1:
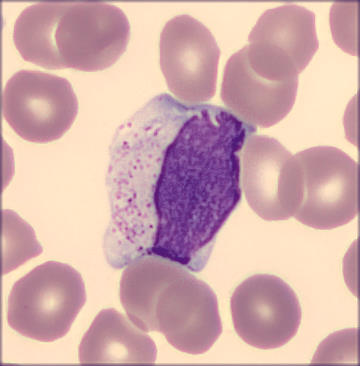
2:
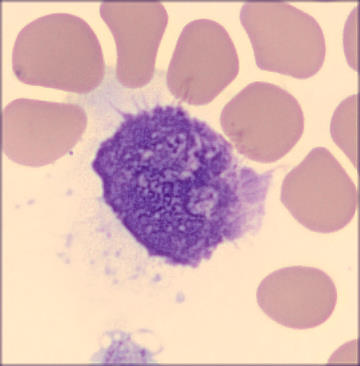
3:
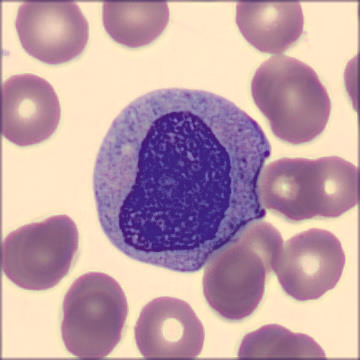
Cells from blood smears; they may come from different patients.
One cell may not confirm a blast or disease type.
1: large granular lymphocyte
2: lysed cell
3: acute promyelocytic leukemia (AML-M3) cell